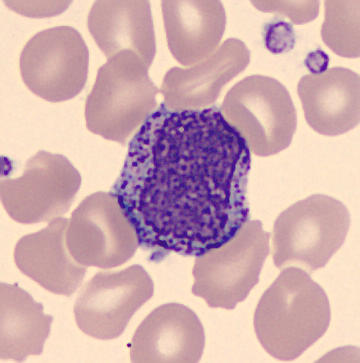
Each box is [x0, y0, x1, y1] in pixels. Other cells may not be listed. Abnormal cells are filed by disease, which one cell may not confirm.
Microscope photo of a blood film.
Myelocyte: [111, 103, 253, 257]